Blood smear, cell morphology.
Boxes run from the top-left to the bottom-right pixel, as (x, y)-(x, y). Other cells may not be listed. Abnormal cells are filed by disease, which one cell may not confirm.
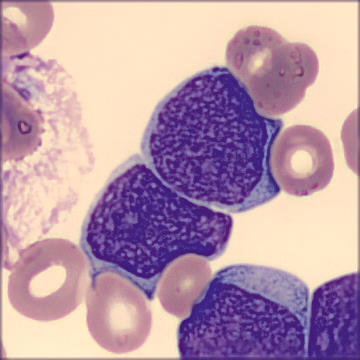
Undifferentiated blast: (81, 154)-(227, 300)
Undifferentiated blast: (138, 66)-(282, 219)